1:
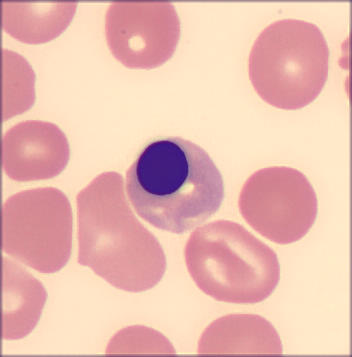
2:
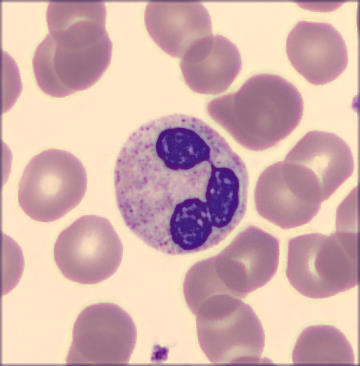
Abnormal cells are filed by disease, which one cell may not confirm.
Stained blood films; one typed cell per picture, not always from one patient.
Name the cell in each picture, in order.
1: erythroblast
2: neutrophil